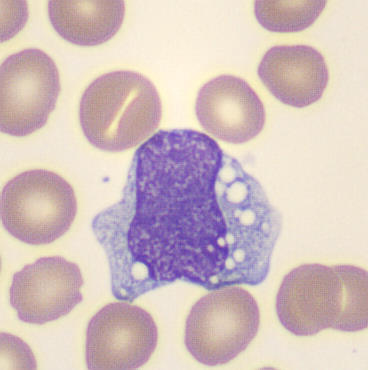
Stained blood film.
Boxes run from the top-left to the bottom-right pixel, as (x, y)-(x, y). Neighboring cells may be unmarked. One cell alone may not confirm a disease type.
Monocyte: (92, 123)-(282, 302)